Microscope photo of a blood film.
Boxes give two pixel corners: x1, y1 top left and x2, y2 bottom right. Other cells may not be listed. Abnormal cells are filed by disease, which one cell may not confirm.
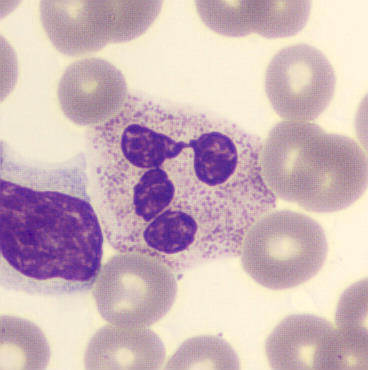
x1=84 y1=88 x2=274 y2=274: neutrophil